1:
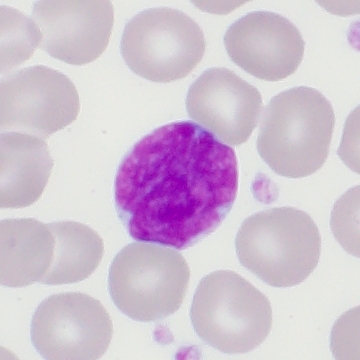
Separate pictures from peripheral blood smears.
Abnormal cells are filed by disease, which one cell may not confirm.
Follicular lymphoma cell.
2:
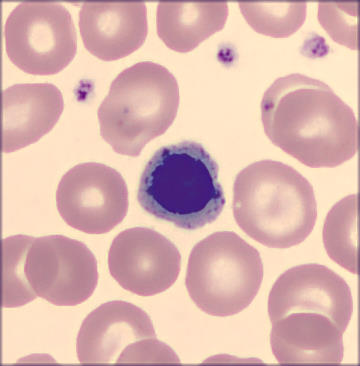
Erythroblast.